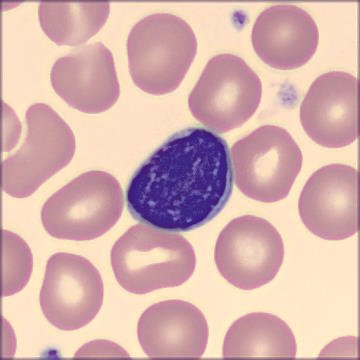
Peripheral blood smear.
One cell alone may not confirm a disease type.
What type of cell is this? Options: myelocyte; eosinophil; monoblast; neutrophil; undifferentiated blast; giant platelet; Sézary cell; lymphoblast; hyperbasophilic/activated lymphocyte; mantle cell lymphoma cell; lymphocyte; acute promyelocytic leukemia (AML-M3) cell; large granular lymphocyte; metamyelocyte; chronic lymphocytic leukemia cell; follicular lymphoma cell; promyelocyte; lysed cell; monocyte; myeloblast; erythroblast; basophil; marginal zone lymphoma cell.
Chronic lymphocytic leukemia cell.